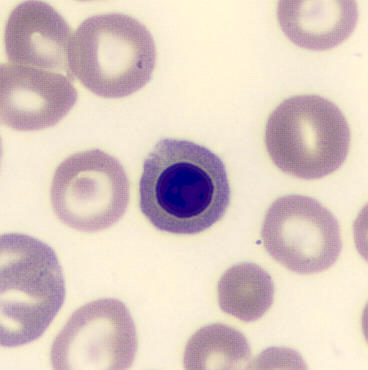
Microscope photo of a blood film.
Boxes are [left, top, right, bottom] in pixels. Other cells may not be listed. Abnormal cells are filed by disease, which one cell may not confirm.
Erythroblast: [137, 135, 233, 238]